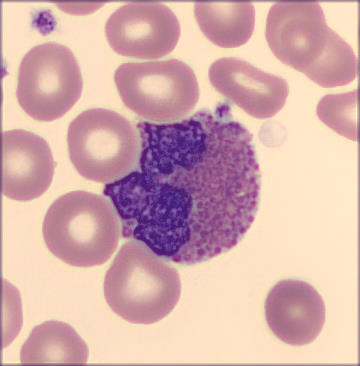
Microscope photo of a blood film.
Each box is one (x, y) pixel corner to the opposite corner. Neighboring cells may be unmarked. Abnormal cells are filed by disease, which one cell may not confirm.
(102, 106) to (263, 266): eosinophil